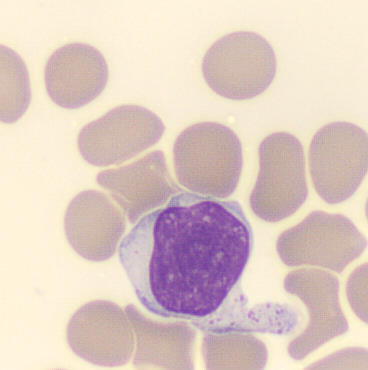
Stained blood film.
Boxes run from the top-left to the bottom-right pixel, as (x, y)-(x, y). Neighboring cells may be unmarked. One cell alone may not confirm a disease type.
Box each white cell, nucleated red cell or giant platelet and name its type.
Large granular lymphocyte: (118, 190)-(256, 323)